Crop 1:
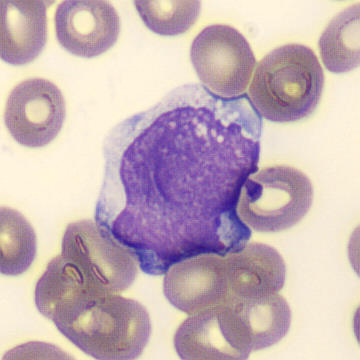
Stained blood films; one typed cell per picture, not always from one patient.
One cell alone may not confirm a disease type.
Acute promyelocytic leukemia (AML-M3) cell.
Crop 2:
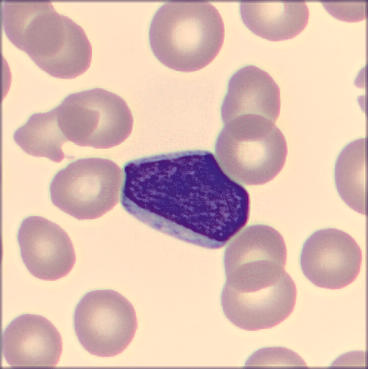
Chronic lymphocytic leukemia cell.